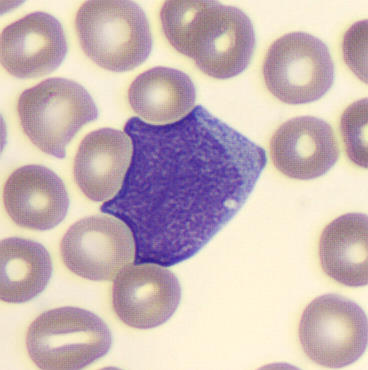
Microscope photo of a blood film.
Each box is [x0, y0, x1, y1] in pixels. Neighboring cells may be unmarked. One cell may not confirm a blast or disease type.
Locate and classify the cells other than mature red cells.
Myeloblast: [100, 101, 271, 271]